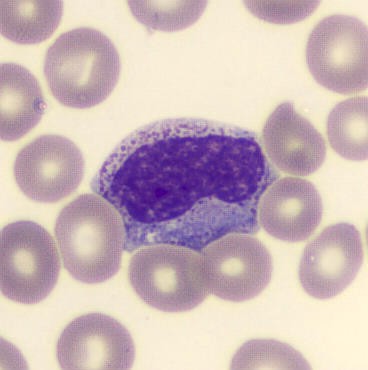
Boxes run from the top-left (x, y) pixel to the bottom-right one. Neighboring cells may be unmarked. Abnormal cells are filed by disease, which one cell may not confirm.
Peripheral blood smear.
Metamyelocyte: (90, 110) to (272, 256)